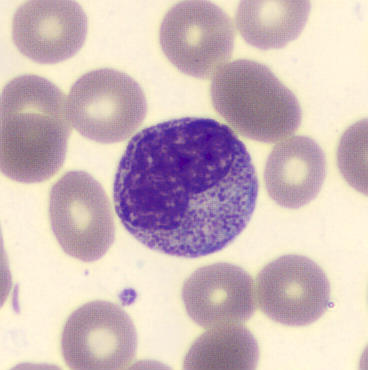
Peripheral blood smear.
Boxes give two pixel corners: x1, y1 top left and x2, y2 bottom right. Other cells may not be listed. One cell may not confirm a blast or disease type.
Metamyelocyte: x1=110 y1=115 x2=262 y2=261